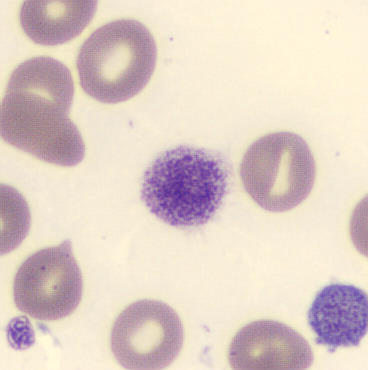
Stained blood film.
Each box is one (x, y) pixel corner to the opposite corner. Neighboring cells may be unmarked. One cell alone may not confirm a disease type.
Giant platelet: (137, 142) to (233, 230)